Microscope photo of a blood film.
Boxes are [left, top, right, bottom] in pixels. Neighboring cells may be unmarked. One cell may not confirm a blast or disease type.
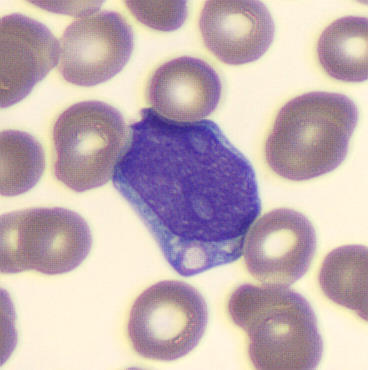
Myeloblast: [107, 107, 265, 278]